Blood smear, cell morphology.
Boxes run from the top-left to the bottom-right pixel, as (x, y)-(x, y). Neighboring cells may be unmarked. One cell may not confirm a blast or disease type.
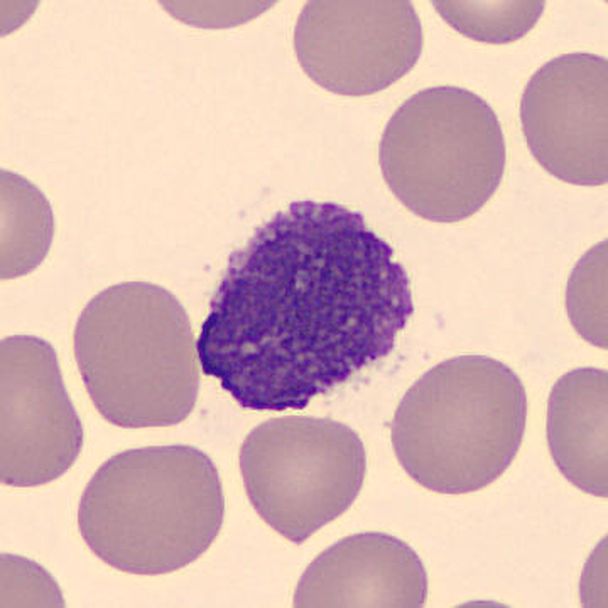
Lysed cell: (196, 197)-(417, 414)